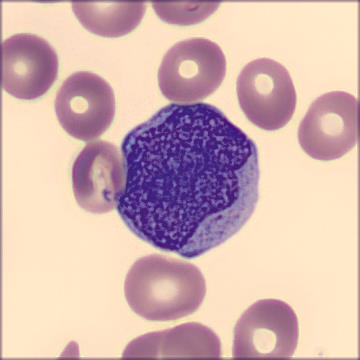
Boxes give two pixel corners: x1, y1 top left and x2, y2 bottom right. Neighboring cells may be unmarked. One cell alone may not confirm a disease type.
Blood smear, cell morphology.
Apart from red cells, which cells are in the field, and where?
Acute promyelocytic leukemia (AML-M3) cell: x1=112 y1=100 x2=263 y2=259